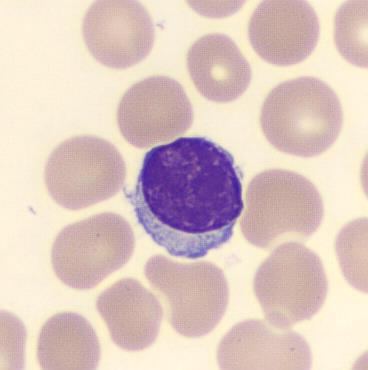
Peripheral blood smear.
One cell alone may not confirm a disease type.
Marginal zone lymphoma cell.